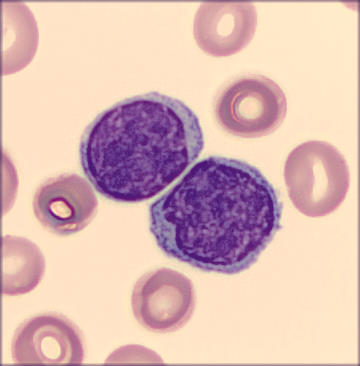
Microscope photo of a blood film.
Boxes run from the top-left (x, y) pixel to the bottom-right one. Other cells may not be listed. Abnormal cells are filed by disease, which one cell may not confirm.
(80, 90) to (203, 204): chronic lymphocytic leukemia cell
(149, 154) to (281, 277): chronic lymphocytic leukemia cell